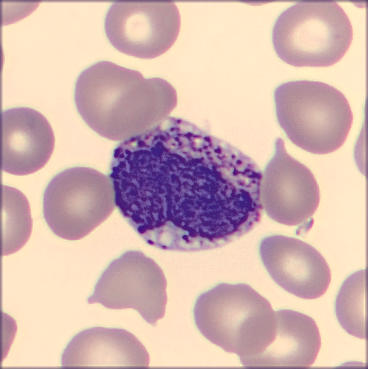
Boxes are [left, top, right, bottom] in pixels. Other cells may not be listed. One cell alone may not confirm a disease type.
Peripheral blood smear.
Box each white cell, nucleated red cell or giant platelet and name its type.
Basophil: [105, 116, 264, 254]